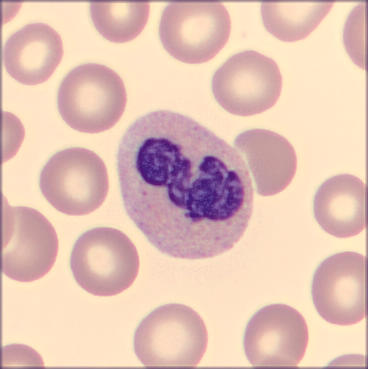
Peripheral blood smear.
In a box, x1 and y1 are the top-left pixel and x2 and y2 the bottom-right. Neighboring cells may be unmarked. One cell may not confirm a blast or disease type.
Neutrophil: x1=115 y1=109 x2=255 y2=262